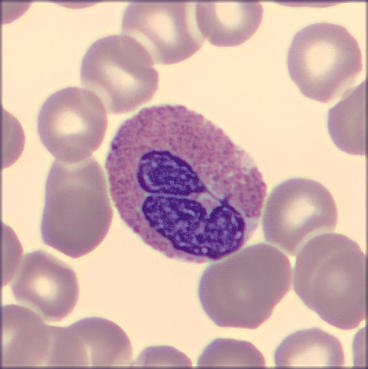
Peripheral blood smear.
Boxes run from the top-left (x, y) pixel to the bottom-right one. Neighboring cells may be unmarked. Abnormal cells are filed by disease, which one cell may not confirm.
(103, 103) to (265, 266): eosinophil